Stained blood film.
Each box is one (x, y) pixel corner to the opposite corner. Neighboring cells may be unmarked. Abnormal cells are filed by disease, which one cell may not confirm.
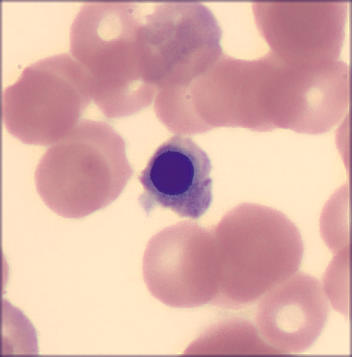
Erythroblast: (138, 135) to (215, 217)